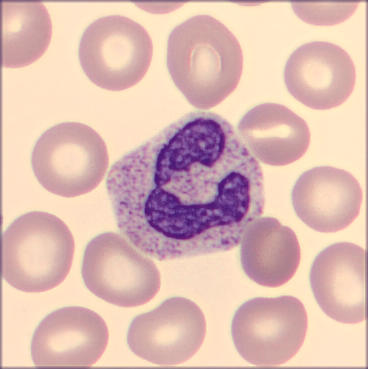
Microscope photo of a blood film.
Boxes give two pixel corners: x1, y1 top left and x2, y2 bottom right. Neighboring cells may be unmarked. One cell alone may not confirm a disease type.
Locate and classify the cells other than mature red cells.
Neutrophil: x1=106 y1=112 x2=265 y2=261